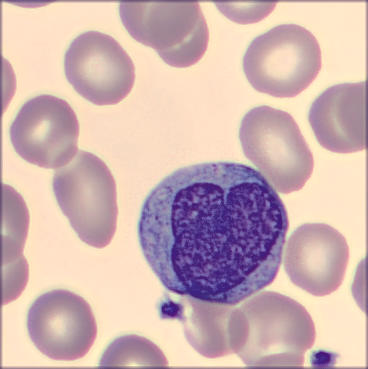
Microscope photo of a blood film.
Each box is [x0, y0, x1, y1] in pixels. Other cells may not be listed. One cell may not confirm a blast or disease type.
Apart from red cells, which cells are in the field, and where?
Monocyte: [134, 158, 290, 304]